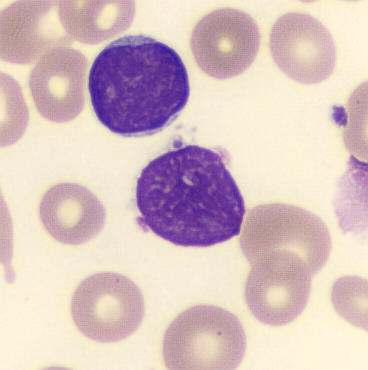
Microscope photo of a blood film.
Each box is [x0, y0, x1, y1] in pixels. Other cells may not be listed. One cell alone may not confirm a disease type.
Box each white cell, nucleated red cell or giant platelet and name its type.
Mantle cell lymphoma cell: [88, 32, 190, 136]
Mantle cell lymphoma cell: [133, 139, 244, 250]